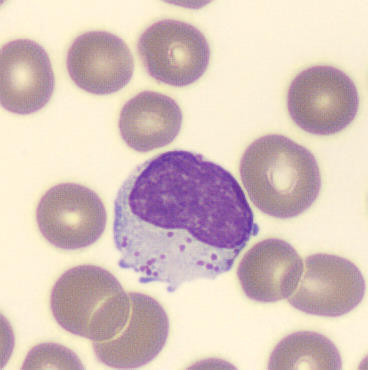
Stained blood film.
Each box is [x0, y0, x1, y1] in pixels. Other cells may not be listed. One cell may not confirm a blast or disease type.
Large granular lymphocyte: [108, 144, 256, 292]